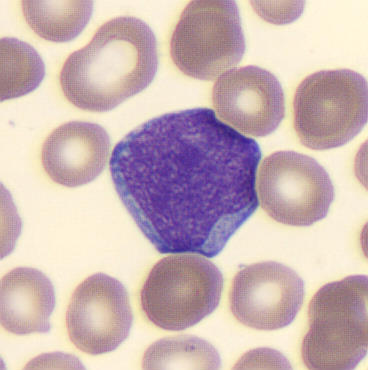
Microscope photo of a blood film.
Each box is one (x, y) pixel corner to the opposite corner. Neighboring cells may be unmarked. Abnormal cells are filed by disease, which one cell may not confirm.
(108, 104) to (266, 260): myeloblast